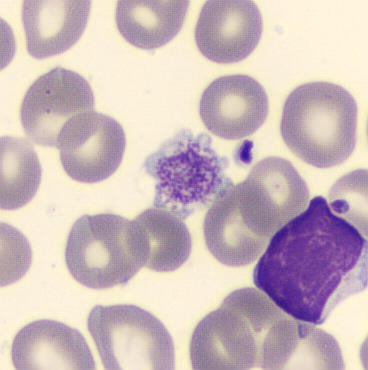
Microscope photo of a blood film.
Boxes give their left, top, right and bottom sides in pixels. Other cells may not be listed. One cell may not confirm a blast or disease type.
left=118, top=126, right=229, bottom=252: giant platelet
left=258, top=170, right=368, bottom=322: lymphocyte